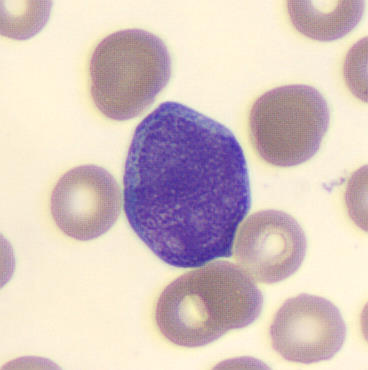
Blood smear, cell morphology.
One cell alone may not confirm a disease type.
Classified as a myeloblast.